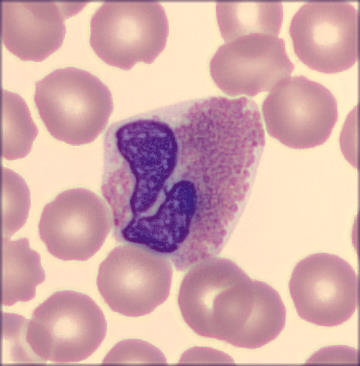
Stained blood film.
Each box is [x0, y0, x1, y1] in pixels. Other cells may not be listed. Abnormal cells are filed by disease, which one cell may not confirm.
[99, 96, 266, 272]: eosinophil